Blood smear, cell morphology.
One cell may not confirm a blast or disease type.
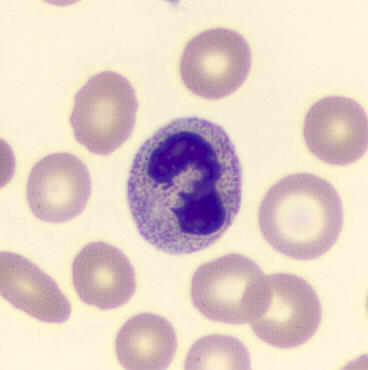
Cell type: neutrophil.